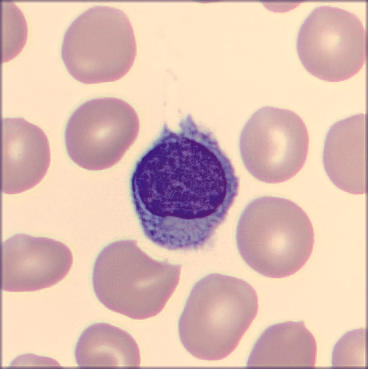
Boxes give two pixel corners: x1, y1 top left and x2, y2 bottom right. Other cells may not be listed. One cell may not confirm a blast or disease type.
Stained blood film.
x1=128 y1=119 x2=239 y2=252: lymphocyte